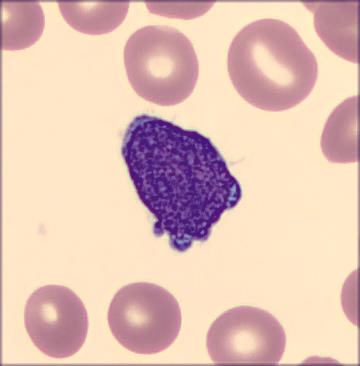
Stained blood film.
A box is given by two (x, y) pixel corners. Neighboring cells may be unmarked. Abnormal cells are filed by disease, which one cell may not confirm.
Lymphoblast: (120, 112)-(241, 251)